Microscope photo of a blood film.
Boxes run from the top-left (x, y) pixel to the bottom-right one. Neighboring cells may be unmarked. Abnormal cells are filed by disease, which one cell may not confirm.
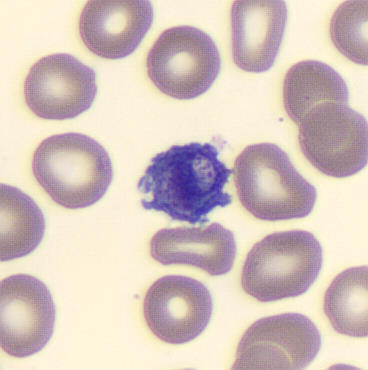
(135, 137) to (235, 226): giant platelet